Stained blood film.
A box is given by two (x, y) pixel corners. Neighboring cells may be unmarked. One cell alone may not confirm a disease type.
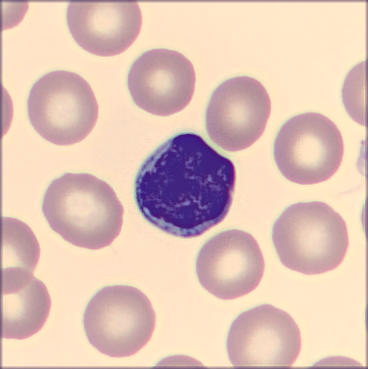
Chronic lymphocytic leukemia cell: (132, 129)-(237, 240)